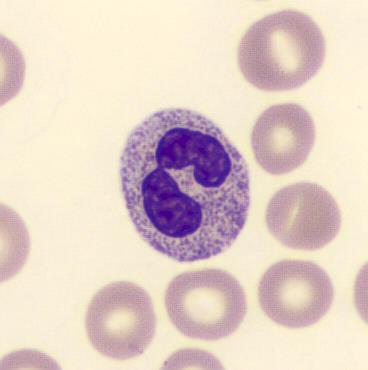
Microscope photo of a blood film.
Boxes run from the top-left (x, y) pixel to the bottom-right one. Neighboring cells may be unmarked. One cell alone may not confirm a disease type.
Neutrophil: (117, 103) to (254, 263)